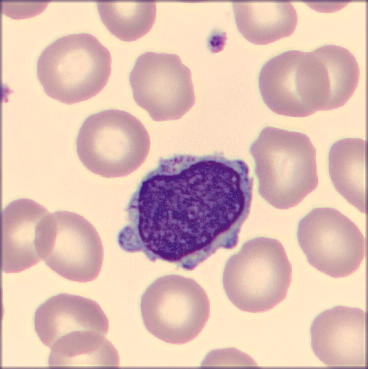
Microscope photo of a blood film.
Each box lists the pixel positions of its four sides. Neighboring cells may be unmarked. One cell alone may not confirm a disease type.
Large granular lymphocyte: left=123, top=150, right=253, bottom=270